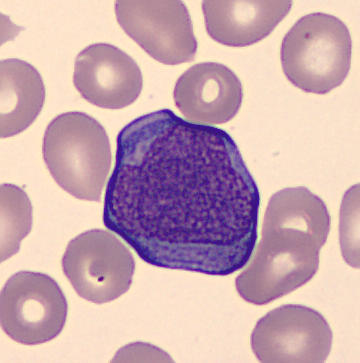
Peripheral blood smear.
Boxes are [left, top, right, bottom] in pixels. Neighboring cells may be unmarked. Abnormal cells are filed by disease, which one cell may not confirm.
Myeloblast: [100, 108, 260, 275]